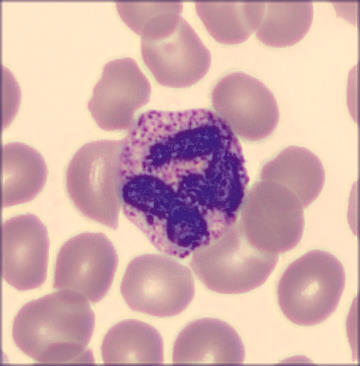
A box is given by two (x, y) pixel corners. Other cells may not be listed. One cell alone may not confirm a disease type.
Stained blood film.
Basophil: (115, 105)-(250, 258)